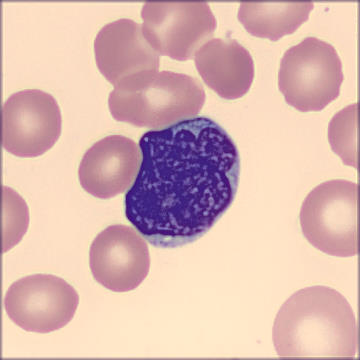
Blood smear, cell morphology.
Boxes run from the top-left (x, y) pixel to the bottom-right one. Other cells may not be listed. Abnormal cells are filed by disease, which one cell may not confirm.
(123, 114) to (243, 251): undifferentiated blast